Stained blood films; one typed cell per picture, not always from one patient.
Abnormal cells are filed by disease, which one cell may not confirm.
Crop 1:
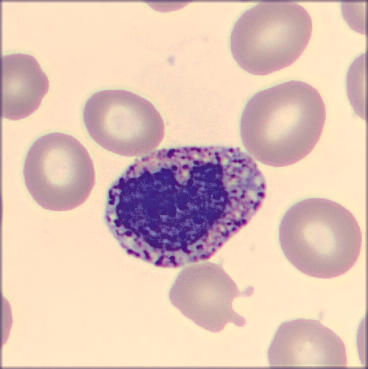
Basophil.
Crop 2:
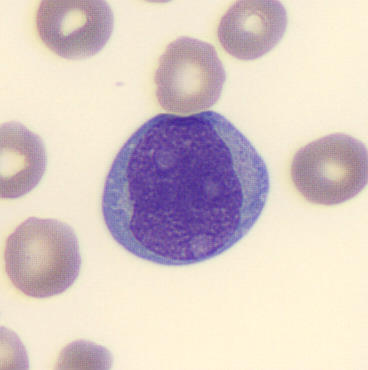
Myeloblast.
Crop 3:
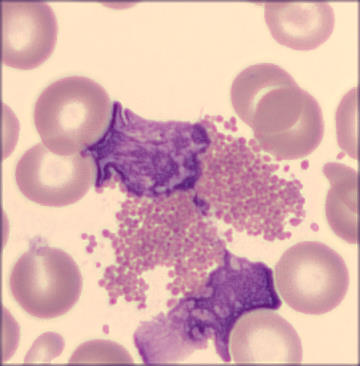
Lysed cell.
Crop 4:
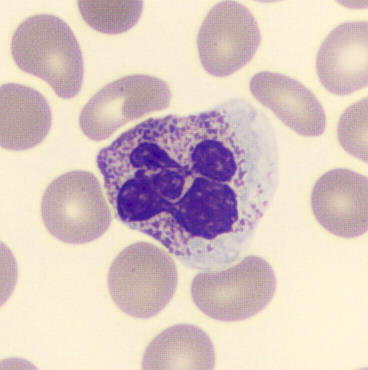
Neutrophil.